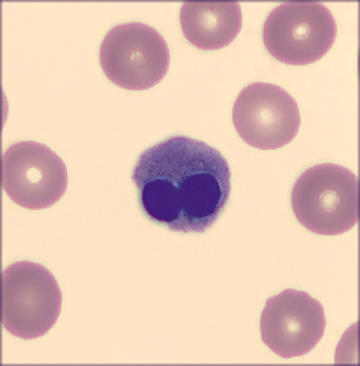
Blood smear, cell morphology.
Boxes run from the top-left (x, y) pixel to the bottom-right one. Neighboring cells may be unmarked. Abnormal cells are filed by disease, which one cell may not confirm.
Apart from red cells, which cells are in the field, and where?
Erythroblast: (131, 134) to (232, 235)